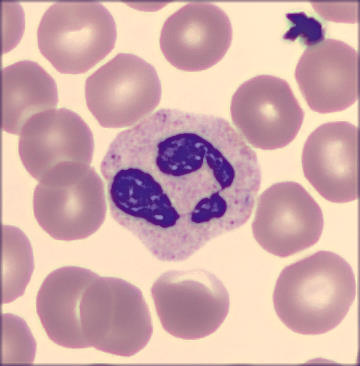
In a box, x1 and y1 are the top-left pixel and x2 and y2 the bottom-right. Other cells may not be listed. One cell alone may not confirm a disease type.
Blood smear, cell morphology.
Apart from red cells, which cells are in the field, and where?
Neutrophil: x1=101 y1=107 x2=260 y2=262